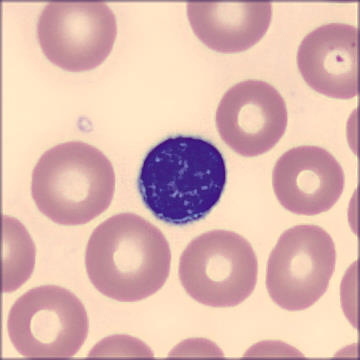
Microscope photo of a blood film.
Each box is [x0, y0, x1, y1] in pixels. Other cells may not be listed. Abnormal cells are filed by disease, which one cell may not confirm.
[137, 132, 227, 226]: chronic lymphocytic leukemia cell